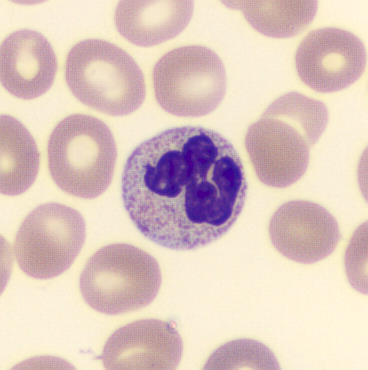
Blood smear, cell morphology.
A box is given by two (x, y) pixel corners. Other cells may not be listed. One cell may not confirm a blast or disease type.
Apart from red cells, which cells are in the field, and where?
Neutrophil: (119, 122)-(250, 253)